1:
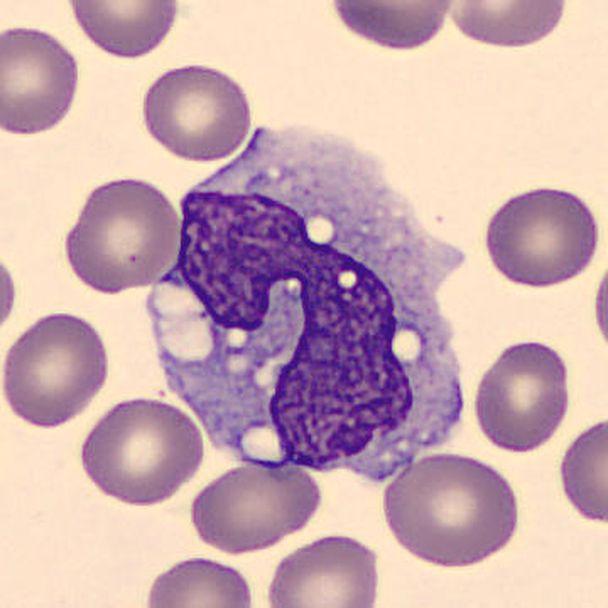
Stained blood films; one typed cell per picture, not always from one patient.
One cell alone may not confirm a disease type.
Monocyte.
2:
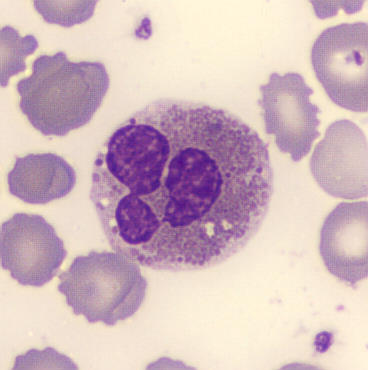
Eosinophil.
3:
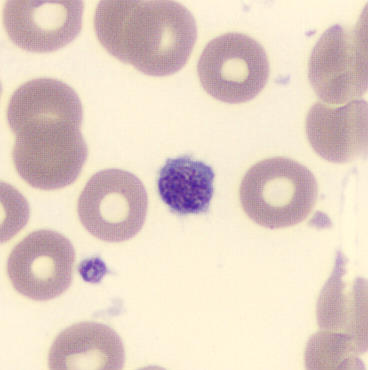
Giant platelet.
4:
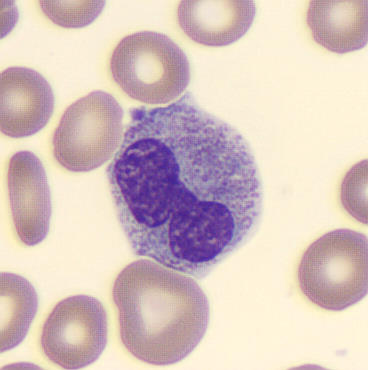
Metamyelocyte.
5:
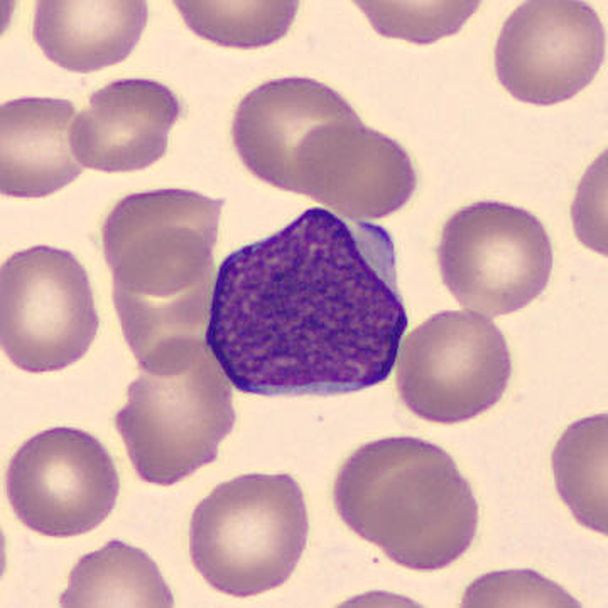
Undifferentiated blast.
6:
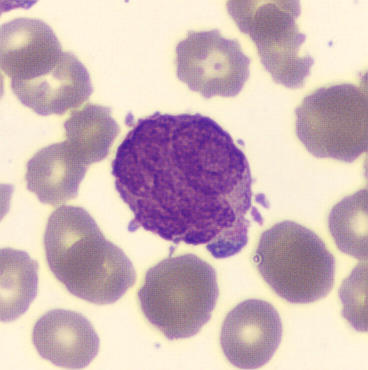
Acute promyelocytic leukemia (AML-M3) cell.